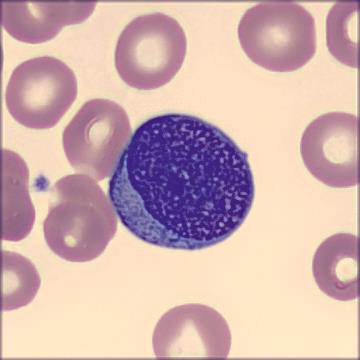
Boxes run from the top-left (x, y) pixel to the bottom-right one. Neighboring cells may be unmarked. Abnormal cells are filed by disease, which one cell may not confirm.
Peripheral blood smear.
(107, 111) to (257, 253): myeloblast